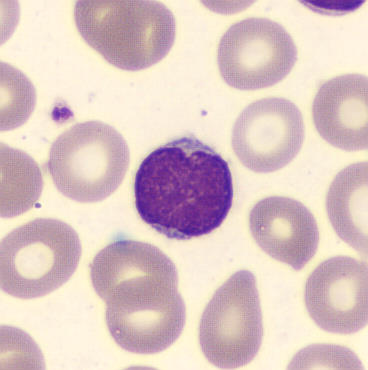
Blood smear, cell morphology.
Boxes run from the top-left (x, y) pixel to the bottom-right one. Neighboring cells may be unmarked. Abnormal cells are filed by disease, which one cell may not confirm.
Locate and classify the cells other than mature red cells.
Mantle cell lymphoma cell: (132, 134) to (235, 242)